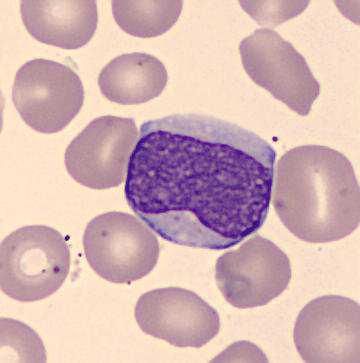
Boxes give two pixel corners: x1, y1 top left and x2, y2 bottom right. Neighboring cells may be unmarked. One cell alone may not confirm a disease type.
Stained blood film.
Monocyte: x1=122 y1=111 x2=273 y2=253